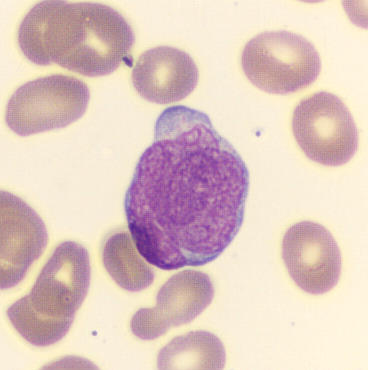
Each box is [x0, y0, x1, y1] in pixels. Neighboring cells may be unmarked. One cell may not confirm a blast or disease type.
Blood smear, cell morphology.
[120, 105, 254, 273]: acute promyelocytic leukemia (AML-M3) cell